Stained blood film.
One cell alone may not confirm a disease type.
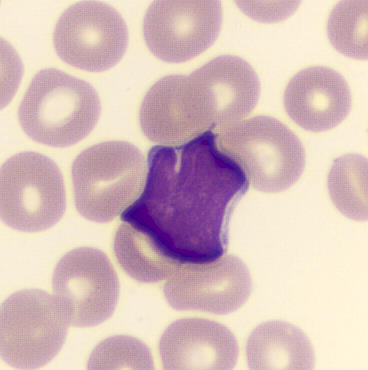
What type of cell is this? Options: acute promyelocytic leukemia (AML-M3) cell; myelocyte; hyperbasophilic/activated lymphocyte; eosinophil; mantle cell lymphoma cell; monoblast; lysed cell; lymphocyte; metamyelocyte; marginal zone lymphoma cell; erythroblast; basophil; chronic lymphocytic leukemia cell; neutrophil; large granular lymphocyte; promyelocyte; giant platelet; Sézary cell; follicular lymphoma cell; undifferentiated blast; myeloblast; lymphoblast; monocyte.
Follicular lymphoma cell.